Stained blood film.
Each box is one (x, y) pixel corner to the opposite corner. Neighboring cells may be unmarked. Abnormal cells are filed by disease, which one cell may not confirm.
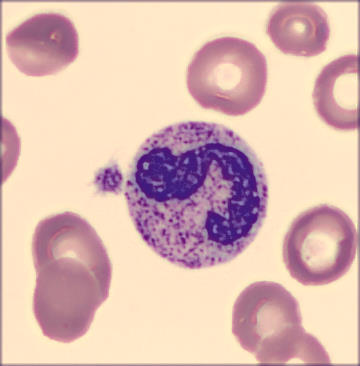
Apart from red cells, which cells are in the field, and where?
Neutrophil: (121, 118) to (269, 271)